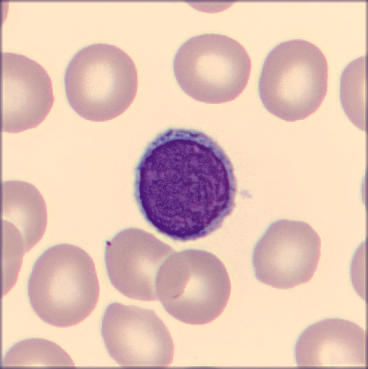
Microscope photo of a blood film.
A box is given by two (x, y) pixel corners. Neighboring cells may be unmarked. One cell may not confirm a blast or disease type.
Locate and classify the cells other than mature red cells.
Lymphocyte: (133, 125)-(237, 241)